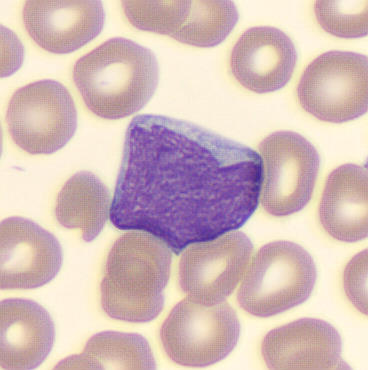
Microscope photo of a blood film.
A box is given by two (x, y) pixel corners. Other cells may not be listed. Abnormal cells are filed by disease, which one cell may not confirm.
Mantle cell lymphoma cell: (106, 107)-(264, 255)